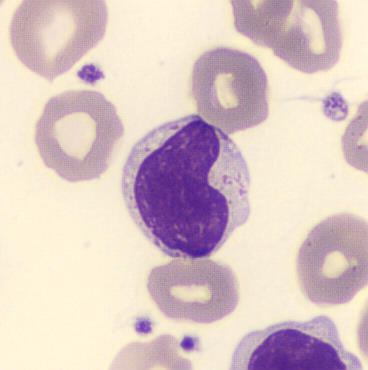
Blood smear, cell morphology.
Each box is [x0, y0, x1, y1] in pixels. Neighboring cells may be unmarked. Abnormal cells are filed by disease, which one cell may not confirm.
Large granular lymphocyte: [121, 112, 253, 261]